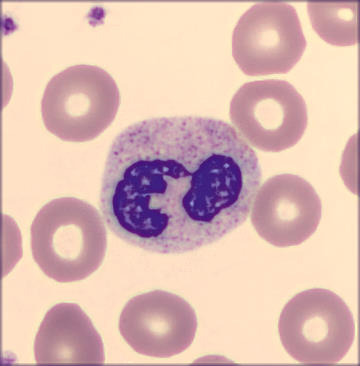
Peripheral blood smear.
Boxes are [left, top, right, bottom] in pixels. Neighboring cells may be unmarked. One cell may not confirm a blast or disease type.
Neutrophil: [98, 113, 261, 257]